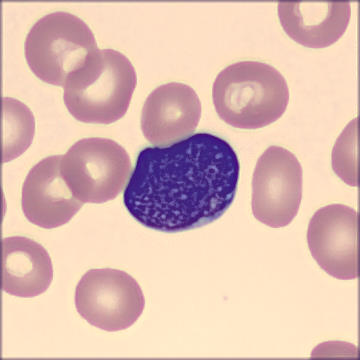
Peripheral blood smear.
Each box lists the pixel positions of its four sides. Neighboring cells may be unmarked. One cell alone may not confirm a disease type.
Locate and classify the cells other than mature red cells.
Undifferentiated blast: left=123, top=131, right=241, bottom=235